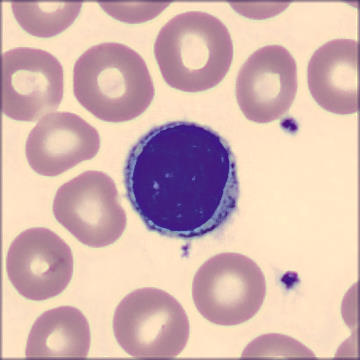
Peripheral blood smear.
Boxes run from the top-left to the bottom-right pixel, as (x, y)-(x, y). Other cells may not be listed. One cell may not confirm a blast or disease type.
(123, 119)-(241, 239): Sézary cell